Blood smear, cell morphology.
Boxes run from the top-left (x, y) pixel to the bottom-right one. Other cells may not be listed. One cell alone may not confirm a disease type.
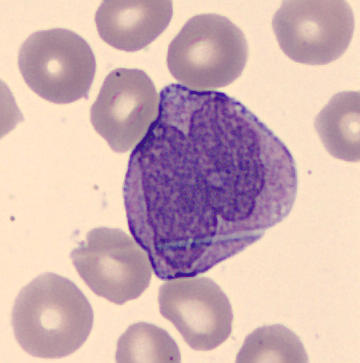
(121, 81) to (297, 280): acute promyelocytic leukemia (AML-M3) cell